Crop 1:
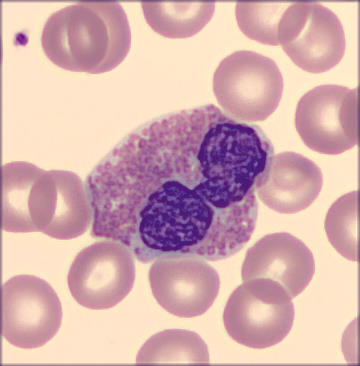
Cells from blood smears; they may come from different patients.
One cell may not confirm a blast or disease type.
Eosinophil.
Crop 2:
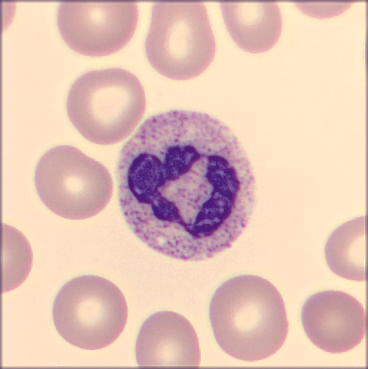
Neutrophil.
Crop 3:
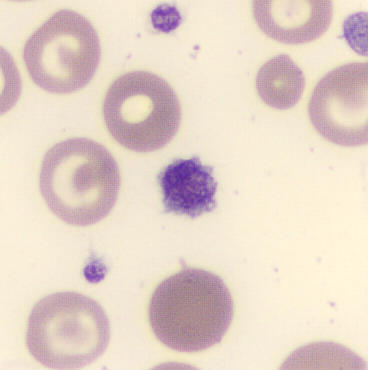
Giant platelet.
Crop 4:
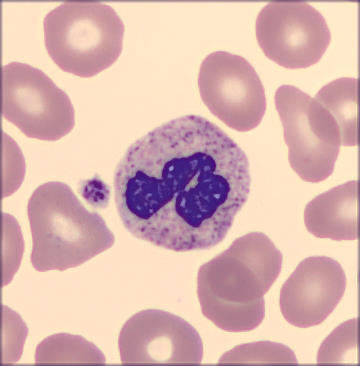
Neutrophil.